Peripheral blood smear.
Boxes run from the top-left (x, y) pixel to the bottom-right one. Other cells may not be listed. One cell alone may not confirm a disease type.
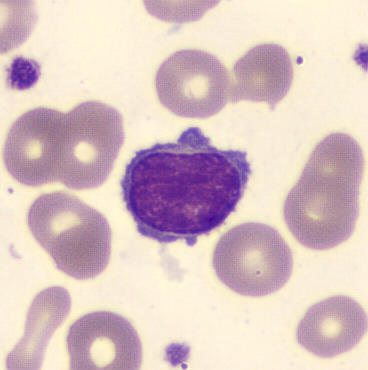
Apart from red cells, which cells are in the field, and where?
Lymphocyte: (119, 124) to (253, 247)